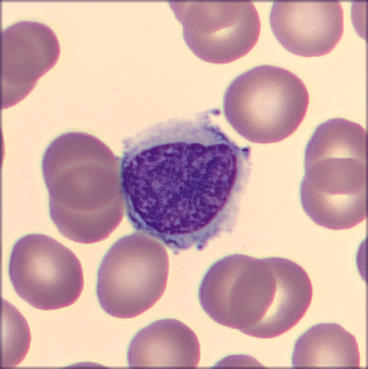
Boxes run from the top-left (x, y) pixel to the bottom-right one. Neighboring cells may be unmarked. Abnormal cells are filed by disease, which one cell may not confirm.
Microscope photo of a blood film.
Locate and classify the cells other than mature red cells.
Lymphocyte: (116, 117) to (252, 253)